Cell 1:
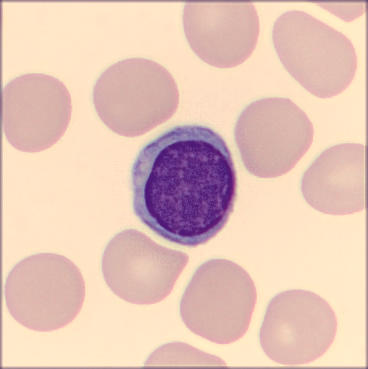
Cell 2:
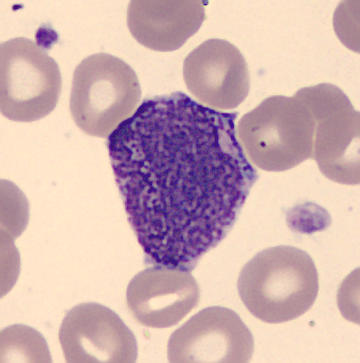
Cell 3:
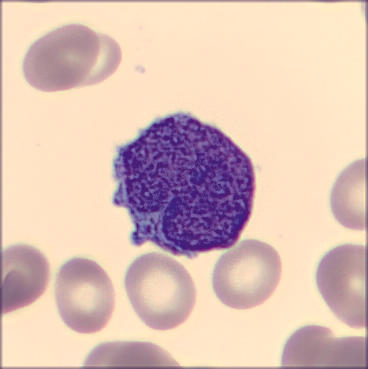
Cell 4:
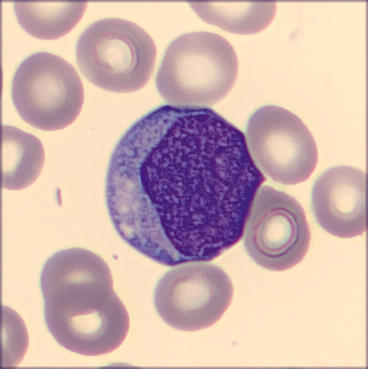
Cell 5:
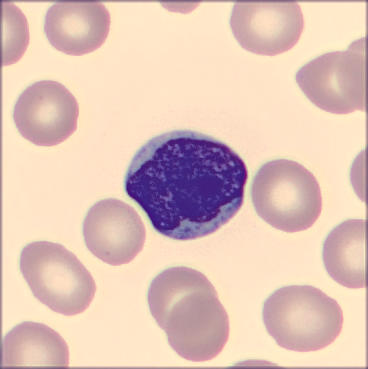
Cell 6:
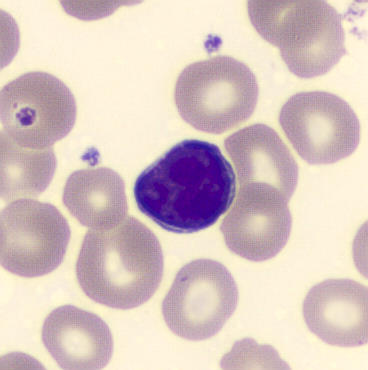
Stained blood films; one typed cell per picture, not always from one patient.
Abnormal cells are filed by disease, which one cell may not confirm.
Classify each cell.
Cell 1: lymphocyte
Cell 2: promyelocyte
Cell 3: acute promyelocytic leukemia (AML-M3) cell
Cell 4: myeloblast
Cell 5: chronic lymphocytic leukemia cell
Cell 6: chronic lymphocytic leukemia cell